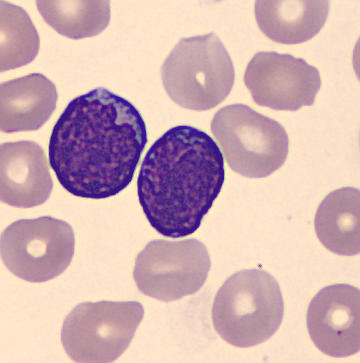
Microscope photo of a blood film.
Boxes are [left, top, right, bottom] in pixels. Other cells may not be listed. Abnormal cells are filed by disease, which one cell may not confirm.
Lymphoblast: [48, 85, 146, 200]
Lymphoblast: [136, 122, 224, 238]